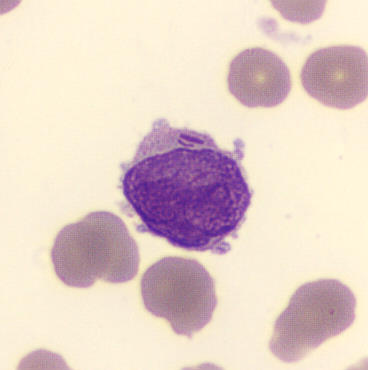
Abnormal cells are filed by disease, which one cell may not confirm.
Peripheral blood smear.
Acute promyelocytic leukemia (AML-M3) cell.